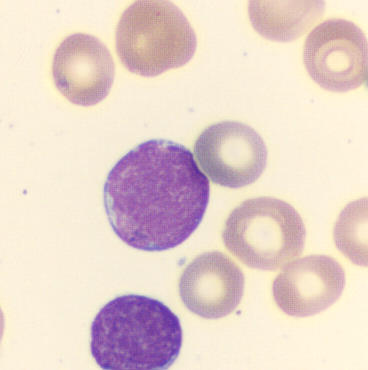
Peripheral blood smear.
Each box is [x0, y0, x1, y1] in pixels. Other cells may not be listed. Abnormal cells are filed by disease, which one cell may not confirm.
Lymphocyte: [98, 282, 192, 366]
Lymphoblast: [101, 134, 210, 254]